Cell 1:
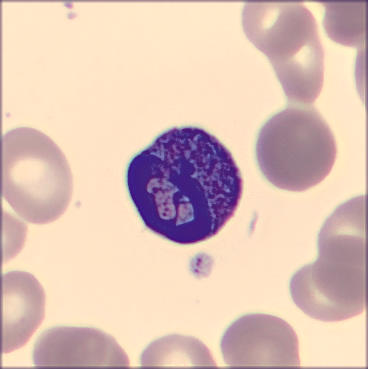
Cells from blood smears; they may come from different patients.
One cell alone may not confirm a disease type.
Acute promyelocytic leukemia (AML-M3) cell.
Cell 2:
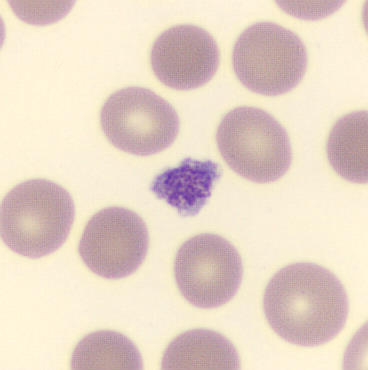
Giant platelet.
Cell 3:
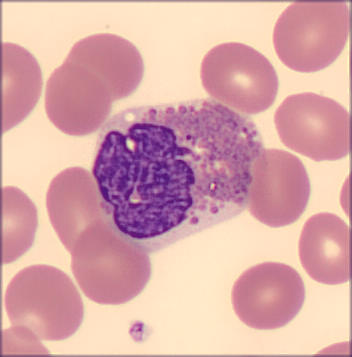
Eosinophil.
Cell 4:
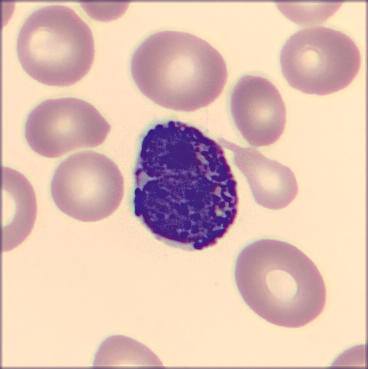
Basophil.
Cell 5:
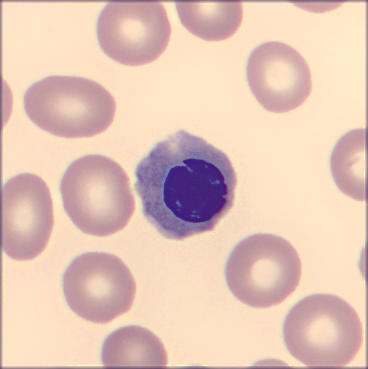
Erythroblast.
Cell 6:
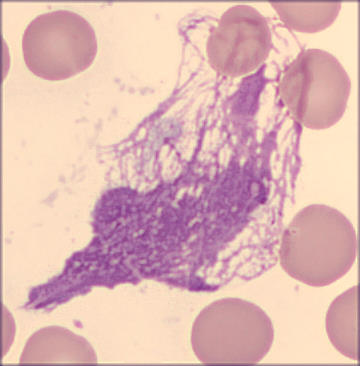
Lysed cell.
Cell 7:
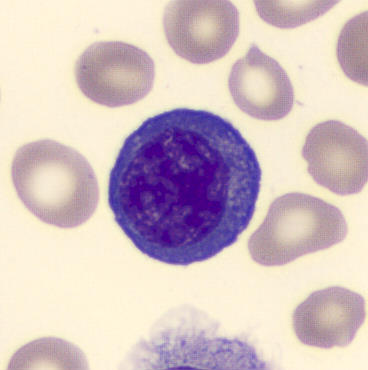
Hyperbasophilic/activated lymphocyte.
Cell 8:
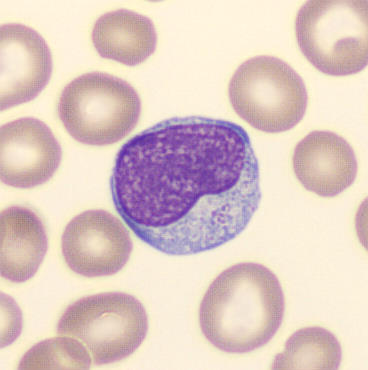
Hyperbasophilic/activated lymphocyte.